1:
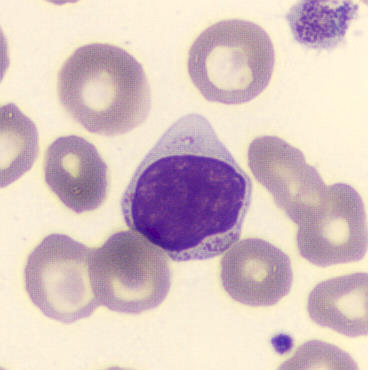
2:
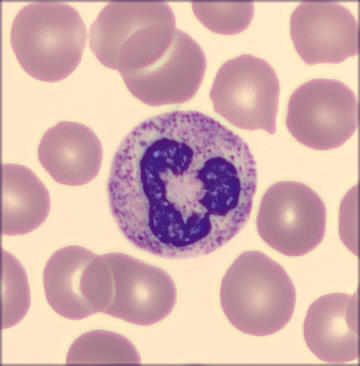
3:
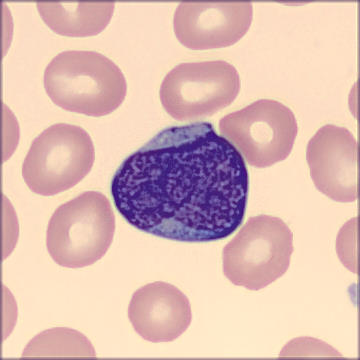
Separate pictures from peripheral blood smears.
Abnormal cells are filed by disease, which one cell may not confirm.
1: large granular lymphocyte
2: neutrophil
3: undifferentiated blast